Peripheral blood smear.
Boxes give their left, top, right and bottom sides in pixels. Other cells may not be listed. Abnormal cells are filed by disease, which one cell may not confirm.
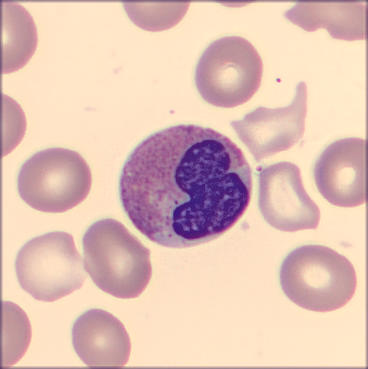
Eosinophil: left=116, top=122, right=253, bottom=249